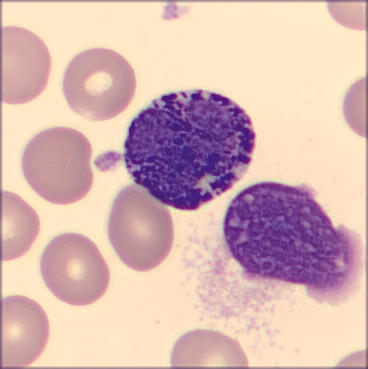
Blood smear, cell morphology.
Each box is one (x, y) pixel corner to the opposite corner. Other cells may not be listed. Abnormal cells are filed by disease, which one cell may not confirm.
Basophil: (122, 85) to (257, 212)
Lysed cell: (212, 179) to (352, 292)